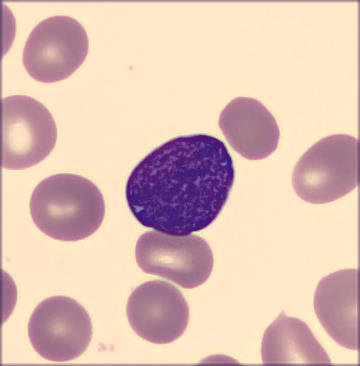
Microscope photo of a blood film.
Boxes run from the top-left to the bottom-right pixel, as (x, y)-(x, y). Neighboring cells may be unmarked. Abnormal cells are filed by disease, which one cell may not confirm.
(124, 133)-(235, 237): follicular lymphoma cell